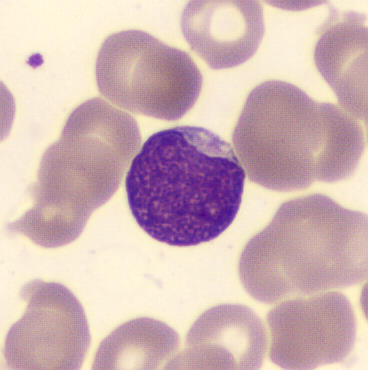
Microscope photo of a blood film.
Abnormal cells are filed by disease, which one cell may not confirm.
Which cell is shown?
The cell is an undifferentiated blast.